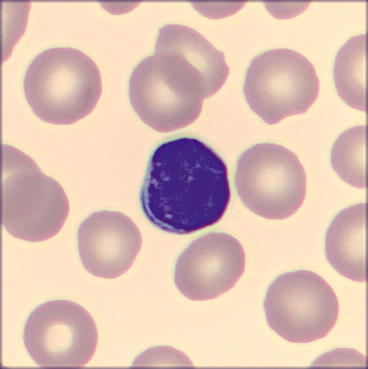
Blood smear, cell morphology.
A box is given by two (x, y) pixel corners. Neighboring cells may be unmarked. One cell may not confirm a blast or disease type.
Chronic lymphocytic leukemia cell: (137, 134)-(231, 235)